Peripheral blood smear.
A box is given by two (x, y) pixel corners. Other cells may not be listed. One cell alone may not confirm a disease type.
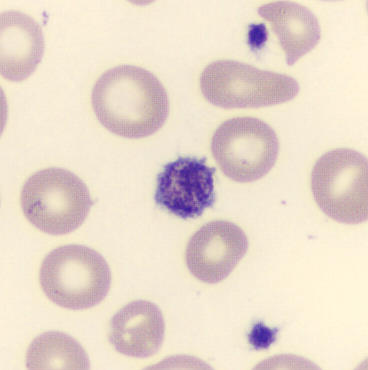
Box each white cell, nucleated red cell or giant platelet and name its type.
Giant platelet: (150, 154)-(218, 221)